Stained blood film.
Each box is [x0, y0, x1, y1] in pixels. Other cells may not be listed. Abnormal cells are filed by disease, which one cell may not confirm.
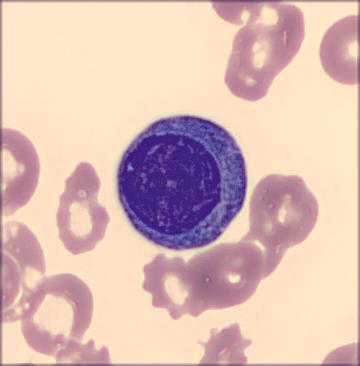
Erythroblast: [113, 112, 250, 253]